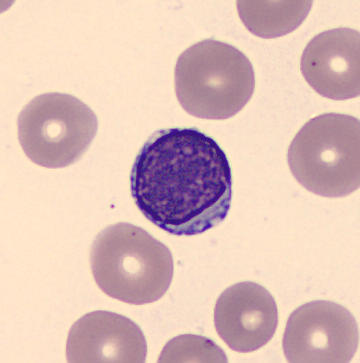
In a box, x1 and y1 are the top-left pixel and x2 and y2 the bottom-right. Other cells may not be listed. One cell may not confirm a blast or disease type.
Microscope photo of a blood film.
Chronic lymphocytic leukemia cell: x1=129 y1=126 x2=234 y2=236